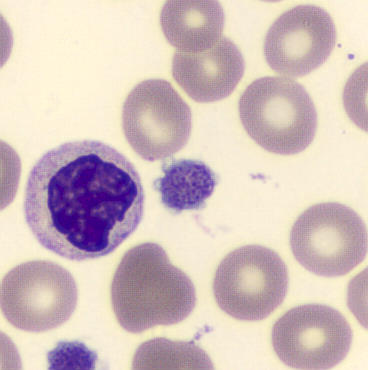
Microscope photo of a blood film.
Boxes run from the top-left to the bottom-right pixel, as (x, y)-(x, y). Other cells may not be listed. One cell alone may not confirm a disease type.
(145, 133)-(269, 257): giant platelet